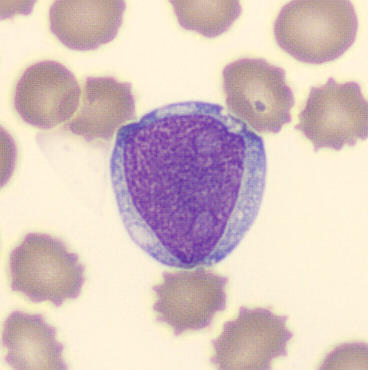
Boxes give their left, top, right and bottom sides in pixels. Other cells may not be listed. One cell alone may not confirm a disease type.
Peripheral blood smear.
Monoblast: left=108, top=97, right=270, bottom=272